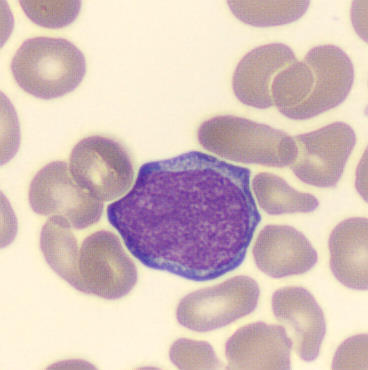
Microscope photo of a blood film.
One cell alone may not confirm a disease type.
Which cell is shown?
Undifferentiated blast.